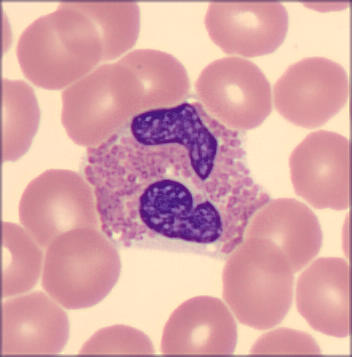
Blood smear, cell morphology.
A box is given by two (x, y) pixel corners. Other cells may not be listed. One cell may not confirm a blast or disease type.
Eosinophil: (84, 99)-(260, 262)